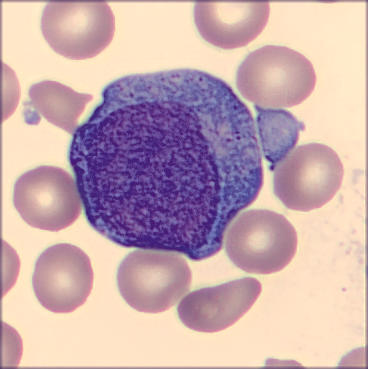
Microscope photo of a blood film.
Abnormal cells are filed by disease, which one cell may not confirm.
Classified as a monoblast.